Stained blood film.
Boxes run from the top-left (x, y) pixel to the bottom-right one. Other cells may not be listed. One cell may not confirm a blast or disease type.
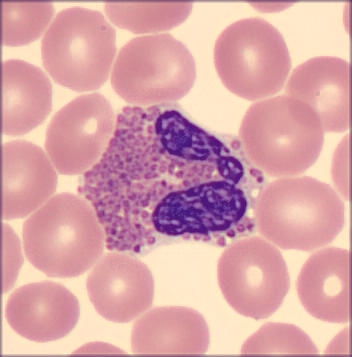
Eosinophil: (81, 99) to (258, 257)